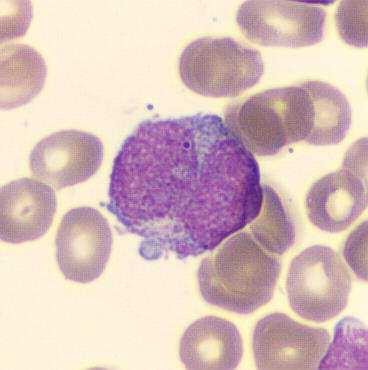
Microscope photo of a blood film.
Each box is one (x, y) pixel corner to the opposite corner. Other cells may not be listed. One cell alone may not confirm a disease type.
(103, 107) to (261, 261): acute promyelocytic leukemia (AML-M3) cell